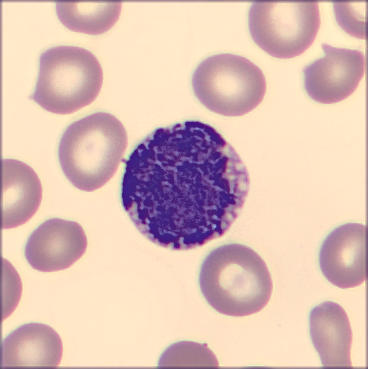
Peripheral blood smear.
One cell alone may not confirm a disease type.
Basophil.